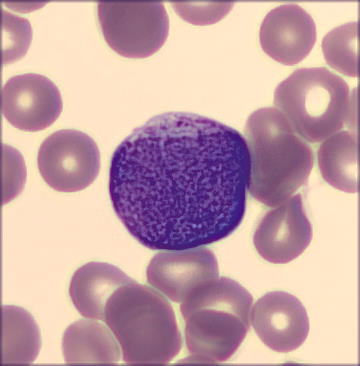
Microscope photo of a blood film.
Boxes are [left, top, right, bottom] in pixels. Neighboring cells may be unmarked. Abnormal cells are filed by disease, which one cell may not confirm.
Myeloblast: [105, 108, 252, 250]